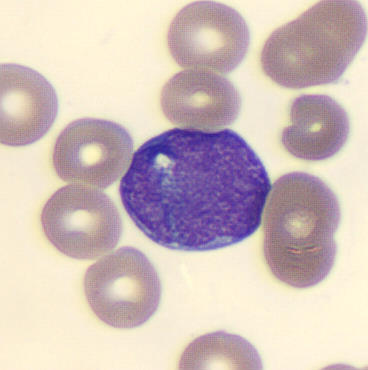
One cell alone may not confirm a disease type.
Blood smear, cell morphology.
This is a myeloblast.